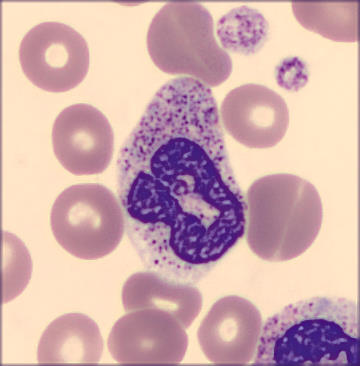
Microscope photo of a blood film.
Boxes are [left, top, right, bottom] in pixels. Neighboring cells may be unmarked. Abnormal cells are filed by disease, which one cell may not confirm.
[114, 76, 246, 285]: neutrophil